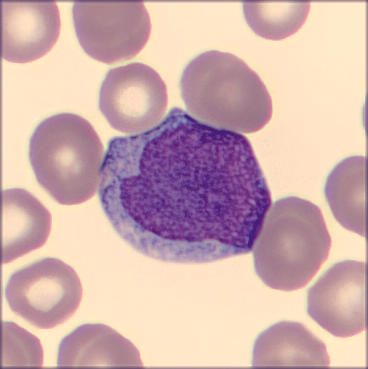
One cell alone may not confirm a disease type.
Stained blood film.
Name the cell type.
The cell is a myeloblast.